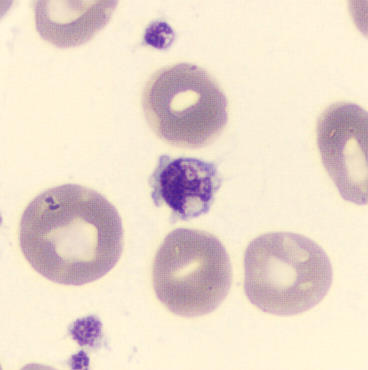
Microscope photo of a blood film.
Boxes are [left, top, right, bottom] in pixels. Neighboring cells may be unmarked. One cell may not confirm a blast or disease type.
Giant platelet: [132, 140, 229, 229]